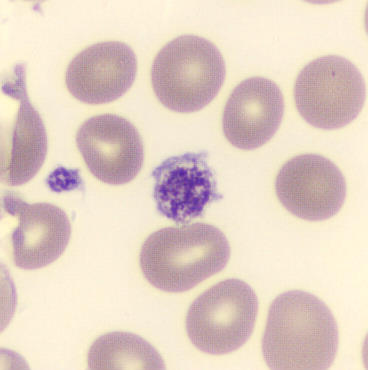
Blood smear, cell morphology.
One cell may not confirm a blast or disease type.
Classified as a giant platelet.